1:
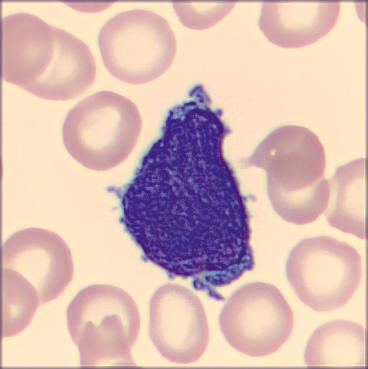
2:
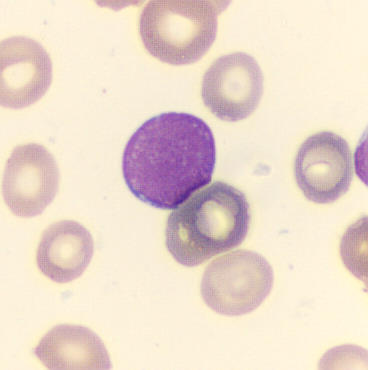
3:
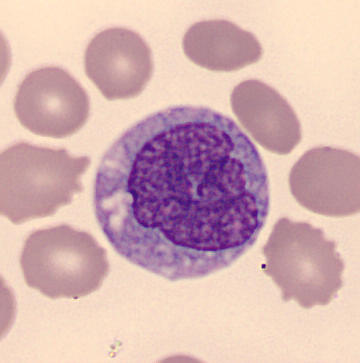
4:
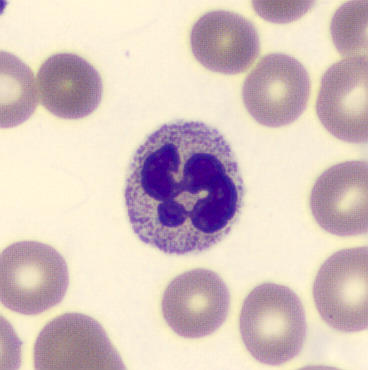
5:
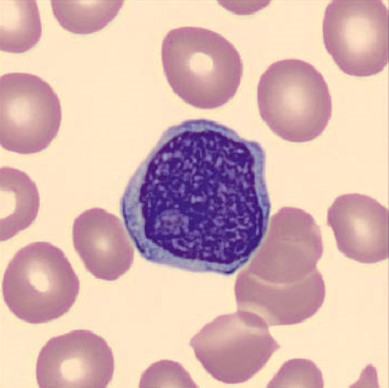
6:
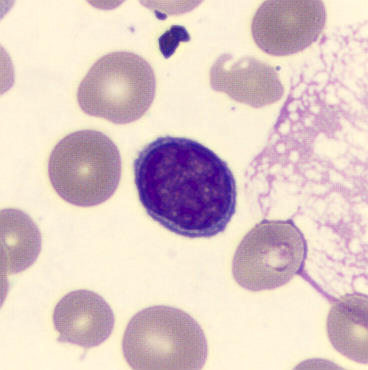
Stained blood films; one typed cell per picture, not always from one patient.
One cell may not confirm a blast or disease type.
1: Sézary cell
2: lymphoblast
3: monoblast
4: neutrophil
5: mantle cell lymphoma cell
6: lymphocyte